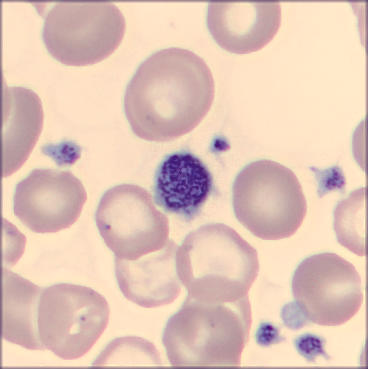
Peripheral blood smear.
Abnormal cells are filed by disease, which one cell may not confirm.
Cell type: giant platelet.